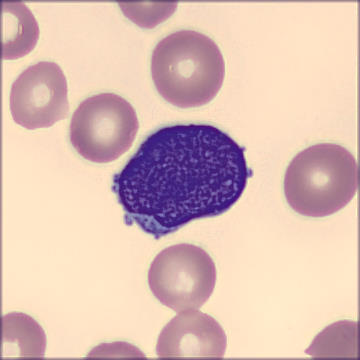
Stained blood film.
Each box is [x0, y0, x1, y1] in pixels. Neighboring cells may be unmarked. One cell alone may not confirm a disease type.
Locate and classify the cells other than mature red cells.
Undifferentiated blast: [112, 119, 252, 240]